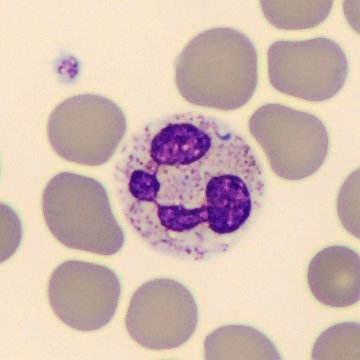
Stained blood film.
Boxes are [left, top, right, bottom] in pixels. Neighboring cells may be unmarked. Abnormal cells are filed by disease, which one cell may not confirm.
Neutrophil: [111, 111, 265, 263]